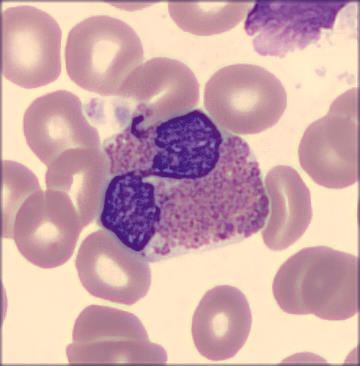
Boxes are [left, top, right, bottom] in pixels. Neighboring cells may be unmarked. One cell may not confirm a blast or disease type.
Microscope photo of a blood film.
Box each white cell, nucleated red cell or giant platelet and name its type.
Eosinophil: [95, 108, 270, 263]
Lysed cell: [242, 1, 351, 58]